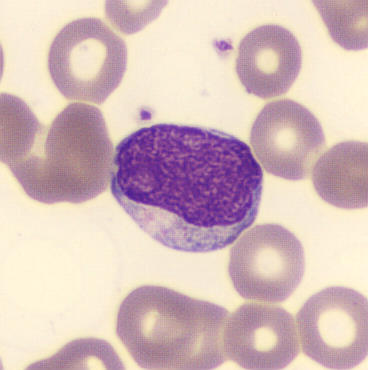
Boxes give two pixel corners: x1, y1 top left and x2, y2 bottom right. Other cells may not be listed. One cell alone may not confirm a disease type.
Peripheral blood smear.
x1=107 y1=119 x2=266 y2=256: undifferentiated blast